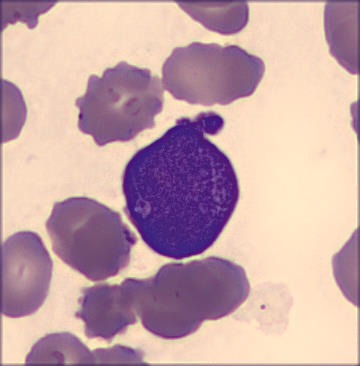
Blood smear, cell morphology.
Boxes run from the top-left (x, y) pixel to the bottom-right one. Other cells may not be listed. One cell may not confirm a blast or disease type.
Acute promyelocytic leukemia (AML-M3) cell: (121, 113) to (241, 259)